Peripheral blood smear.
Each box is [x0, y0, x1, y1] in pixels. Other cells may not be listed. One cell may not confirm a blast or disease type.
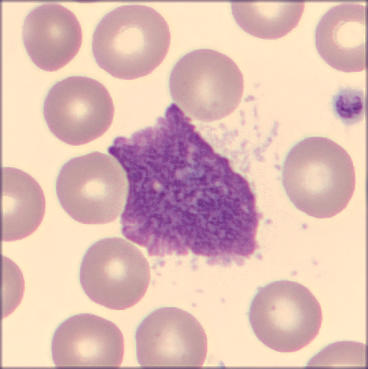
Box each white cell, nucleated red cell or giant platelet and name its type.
Lysed cell: [109, 105, 260, 267]